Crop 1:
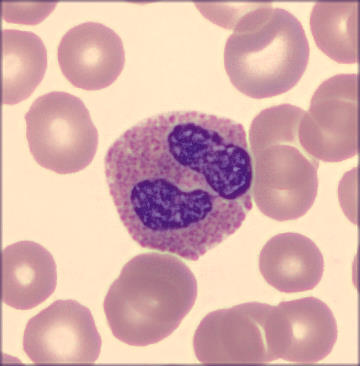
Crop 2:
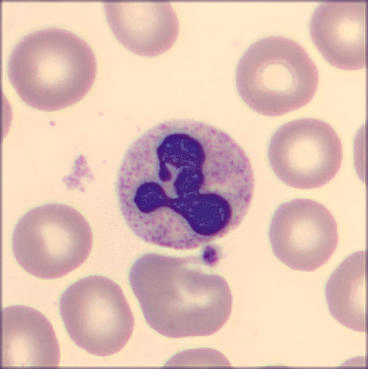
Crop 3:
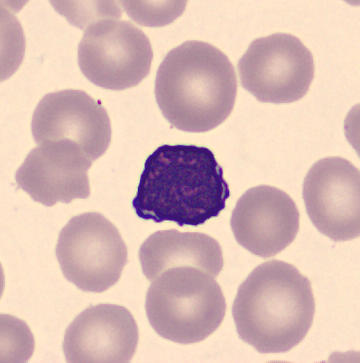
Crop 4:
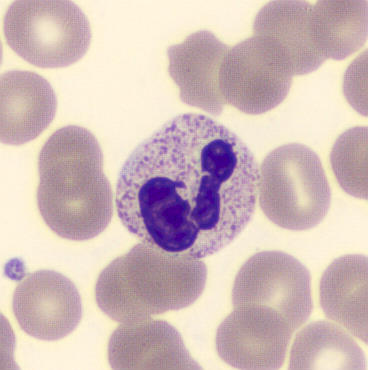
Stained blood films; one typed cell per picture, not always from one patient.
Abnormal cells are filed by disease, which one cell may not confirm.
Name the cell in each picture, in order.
Crop 1: eosinophil
Crop 2: neutrophil
Crop 3: Sézary cell
Crop 4: neutrophil